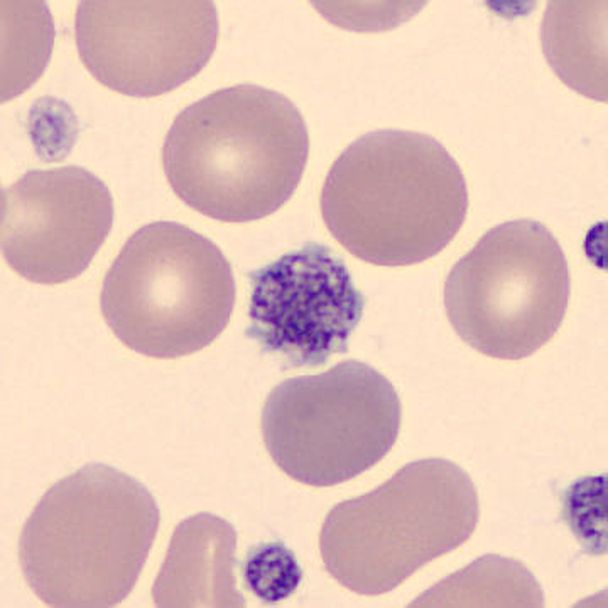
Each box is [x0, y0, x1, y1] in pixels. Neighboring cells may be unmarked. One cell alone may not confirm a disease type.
Blood smear, cell morphology.
[210, 224, 378, 388]: giant platelet